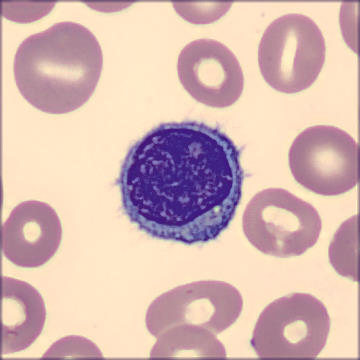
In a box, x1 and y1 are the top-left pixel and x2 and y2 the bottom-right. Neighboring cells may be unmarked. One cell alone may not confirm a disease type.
Microscope photo of a blood film.
x1=116 y1=118 x2=246 y2=247: mantle cell lymphoma cell